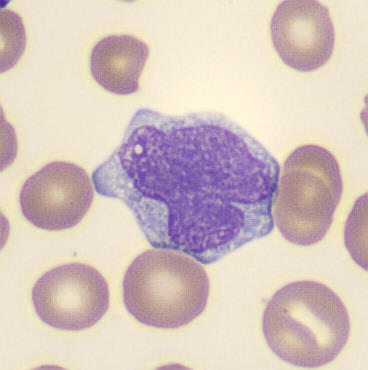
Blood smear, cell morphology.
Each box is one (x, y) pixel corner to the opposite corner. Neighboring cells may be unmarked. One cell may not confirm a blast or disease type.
Monocyte: (87, 103) to (286, 270)